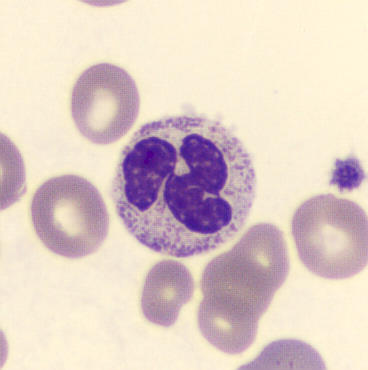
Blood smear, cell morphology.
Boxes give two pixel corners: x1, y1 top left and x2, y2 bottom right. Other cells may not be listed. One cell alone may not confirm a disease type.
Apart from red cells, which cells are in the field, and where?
Neutrophil: x1=110 y1=109 x2=257 y2=259